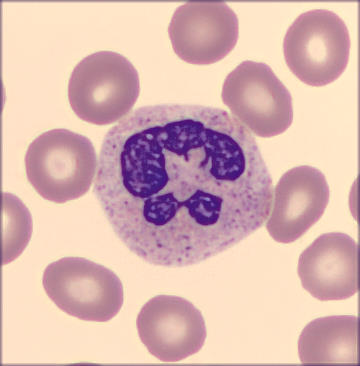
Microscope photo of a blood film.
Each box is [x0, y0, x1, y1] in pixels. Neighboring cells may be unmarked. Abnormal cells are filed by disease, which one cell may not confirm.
[92, 100, 273, 269]: neutrophil